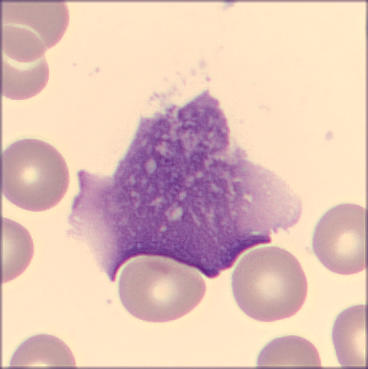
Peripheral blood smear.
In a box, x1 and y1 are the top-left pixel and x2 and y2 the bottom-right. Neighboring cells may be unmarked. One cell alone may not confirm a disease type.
Lysed cell: x1=73 y1=94 x2=291 y2=281